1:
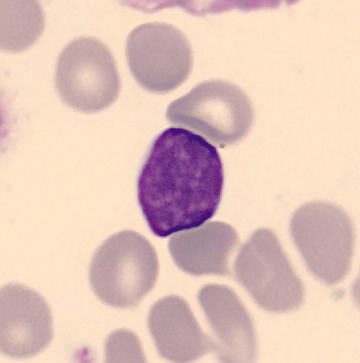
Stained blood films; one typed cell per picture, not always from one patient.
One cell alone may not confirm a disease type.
Follicular lymphoma cell.
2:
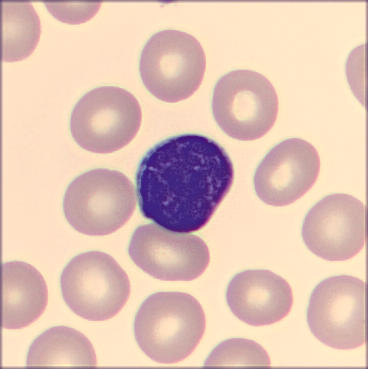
Chronic lymphocytic leukemia cell.
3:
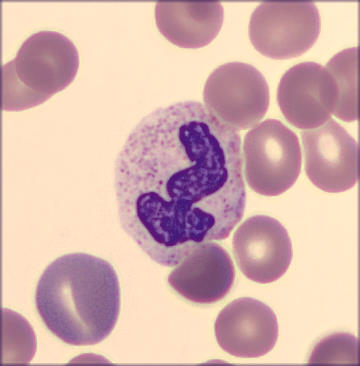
Neutrophil.
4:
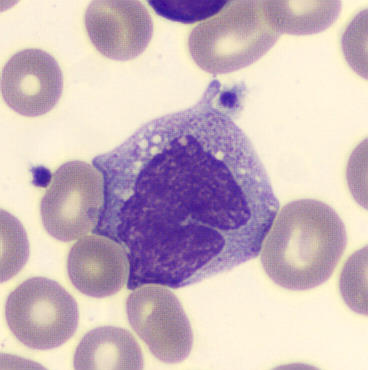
Monocyte.